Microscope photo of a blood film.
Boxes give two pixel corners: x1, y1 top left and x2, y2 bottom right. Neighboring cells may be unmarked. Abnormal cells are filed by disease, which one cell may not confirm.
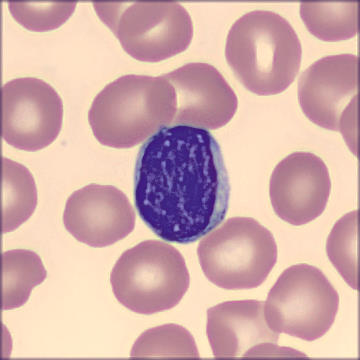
Chronic lymphocytic leukemia cell: x1=131 y1=122 x2=232 y2=243